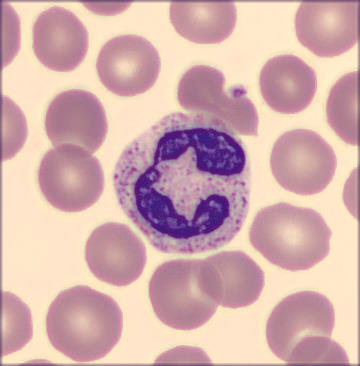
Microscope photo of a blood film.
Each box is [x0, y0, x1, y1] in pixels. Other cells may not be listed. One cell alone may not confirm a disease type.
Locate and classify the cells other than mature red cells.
Neutrophil: [112, 109, 252, 257]